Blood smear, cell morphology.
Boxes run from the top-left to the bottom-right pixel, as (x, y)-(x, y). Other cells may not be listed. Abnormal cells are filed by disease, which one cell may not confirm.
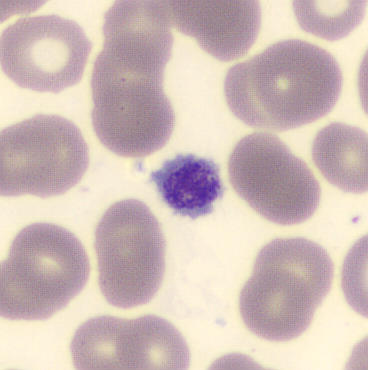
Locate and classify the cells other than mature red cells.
Giant platelet: (151, 153)-(224, 220)